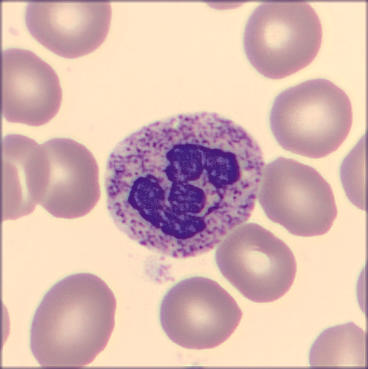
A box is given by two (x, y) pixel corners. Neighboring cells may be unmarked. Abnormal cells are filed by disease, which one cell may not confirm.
Microscope photo of a blood film.
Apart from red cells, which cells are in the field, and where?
Neutrophil: (103, 106)-(263, 258)